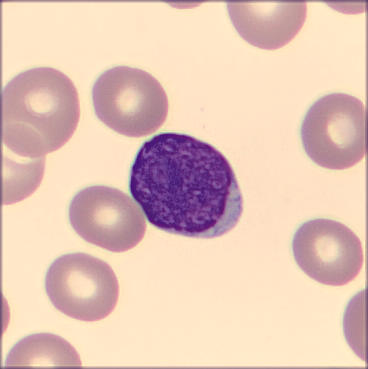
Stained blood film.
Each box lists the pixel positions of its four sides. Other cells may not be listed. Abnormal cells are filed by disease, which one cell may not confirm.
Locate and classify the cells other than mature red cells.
Lymphoblast: left=127, top=131, right=243, bottom=240